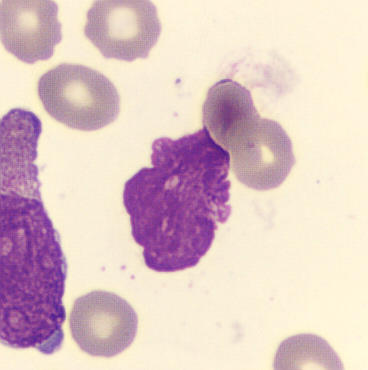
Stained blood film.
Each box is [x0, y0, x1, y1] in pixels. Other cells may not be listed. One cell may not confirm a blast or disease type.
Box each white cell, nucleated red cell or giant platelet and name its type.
Acute promyelocytic leukemia (AML-M3) cell: [0, 106, 73, 347]
Acute promyelocytic leukemia (AML-M3) cell: [120, 128, 234, 273]